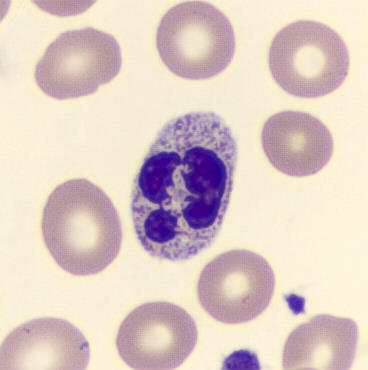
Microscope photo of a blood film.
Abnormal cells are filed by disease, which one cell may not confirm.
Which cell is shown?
Neutrophil.